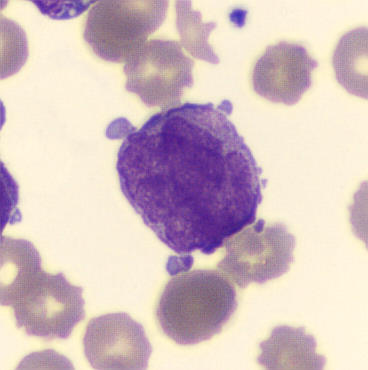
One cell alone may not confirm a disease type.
Stained blood film.
Cell type: acute promyelocytic leukemia (AML-M3) cell.